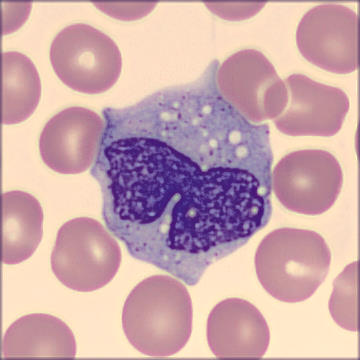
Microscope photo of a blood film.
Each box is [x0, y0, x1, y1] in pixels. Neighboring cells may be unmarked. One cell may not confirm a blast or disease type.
Monocyte: [91, 76, 273, 288]